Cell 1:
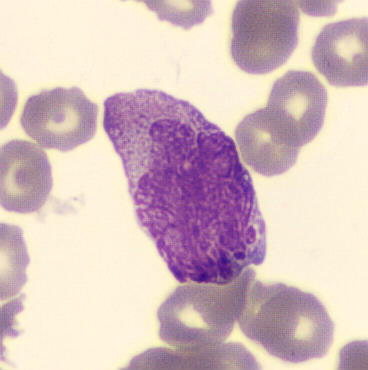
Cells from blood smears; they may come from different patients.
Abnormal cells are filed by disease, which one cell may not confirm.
Acute promyelocytic leukemia (AML-M3) cell.
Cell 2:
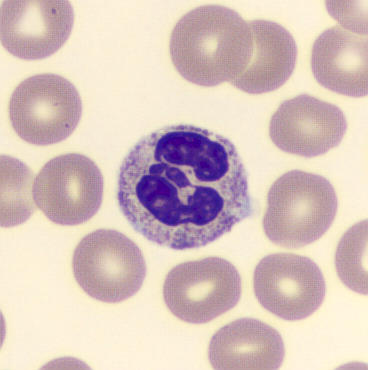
Neutrophil.
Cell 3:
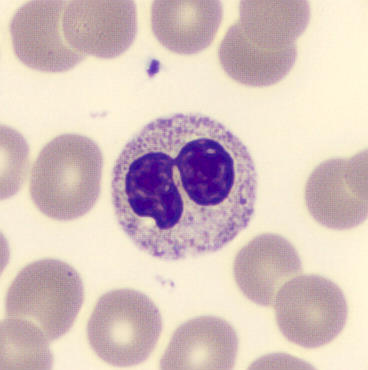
Neutrophil.